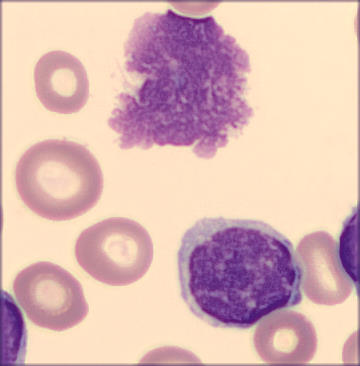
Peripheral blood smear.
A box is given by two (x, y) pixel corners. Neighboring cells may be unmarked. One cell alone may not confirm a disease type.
Chronic lymphocytic leukemia cell: (176, 213)-(301, 330)
Chronic lymphocytic leukemia cell: (336, 195)-(359, 298)